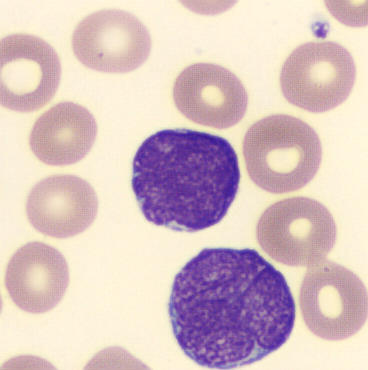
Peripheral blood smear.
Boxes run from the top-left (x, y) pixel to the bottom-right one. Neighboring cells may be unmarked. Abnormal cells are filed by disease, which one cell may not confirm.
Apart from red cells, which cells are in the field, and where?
Mantle cell lymphoma cell: (127, 124) to (243, 235)
Mantle cell lymphoma cell: (165, 244) to (294, 370)